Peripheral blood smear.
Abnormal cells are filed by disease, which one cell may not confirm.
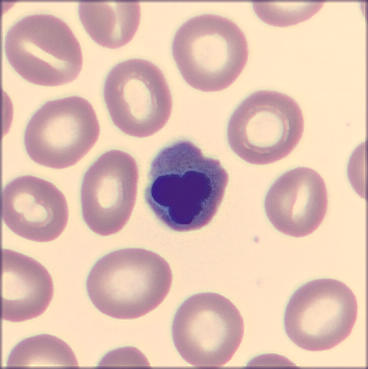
Erythroblast.